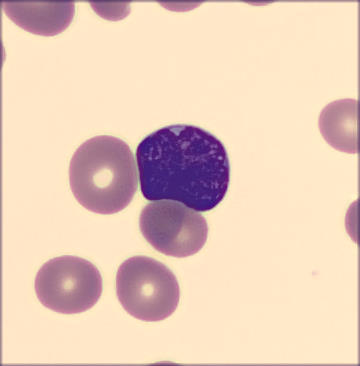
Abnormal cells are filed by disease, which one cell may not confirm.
Blood smear, cell morphology.
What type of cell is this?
Follicular lymphoma cell.